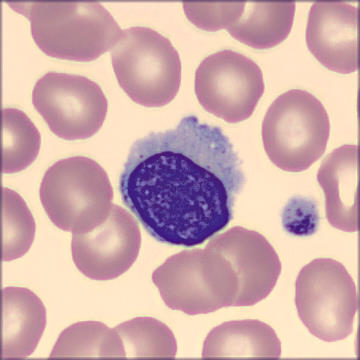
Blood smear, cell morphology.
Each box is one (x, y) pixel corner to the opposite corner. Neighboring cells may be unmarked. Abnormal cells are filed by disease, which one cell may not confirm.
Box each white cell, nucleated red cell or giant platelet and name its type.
Large granular lymphocyte: (119, 116) to (245, 247)